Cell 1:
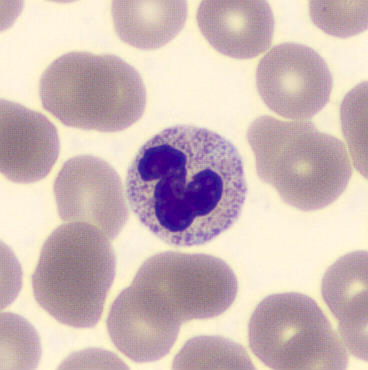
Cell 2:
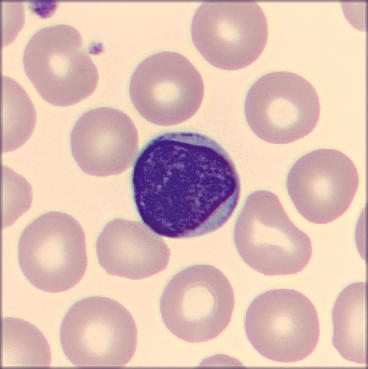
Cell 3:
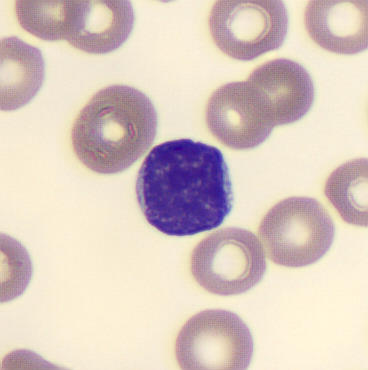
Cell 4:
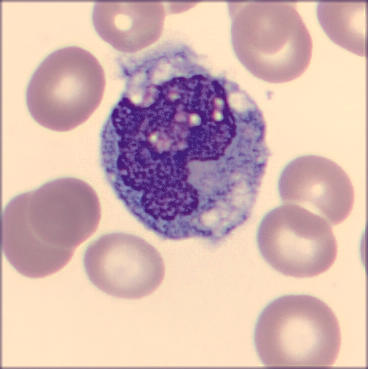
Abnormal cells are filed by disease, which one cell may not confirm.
Cells from blood smears; they may come from different patients.
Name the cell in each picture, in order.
Cell 1: neutrophil
Cell 2: chronic lymphocytic leukemia cell
Cell 3: lymphoblast
Cell 4: monocyte